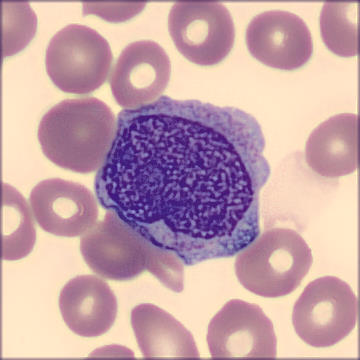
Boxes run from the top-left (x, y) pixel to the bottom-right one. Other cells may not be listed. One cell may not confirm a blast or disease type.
Peripheral blood smear.
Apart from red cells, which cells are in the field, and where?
Acute promyelocytic leukemia (AML-M3) cell: (94, 96) to (267, 273)